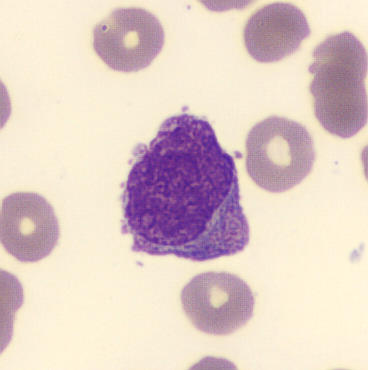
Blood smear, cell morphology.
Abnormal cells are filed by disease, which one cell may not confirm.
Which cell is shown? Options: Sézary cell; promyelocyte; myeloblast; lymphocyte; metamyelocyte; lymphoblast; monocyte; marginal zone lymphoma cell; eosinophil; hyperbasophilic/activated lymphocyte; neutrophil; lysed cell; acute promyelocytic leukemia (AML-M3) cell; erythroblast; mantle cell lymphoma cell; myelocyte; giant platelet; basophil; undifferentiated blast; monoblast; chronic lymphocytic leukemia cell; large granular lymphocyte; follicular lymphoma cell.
Acute promyelocytic leukemia (AML-M3) cell.